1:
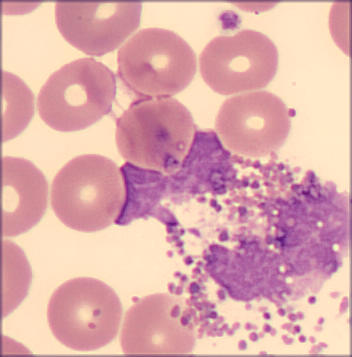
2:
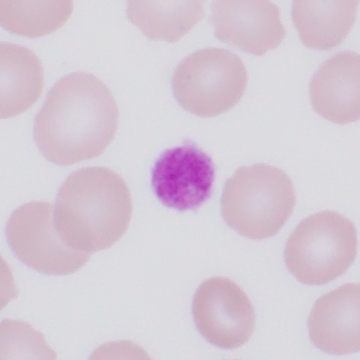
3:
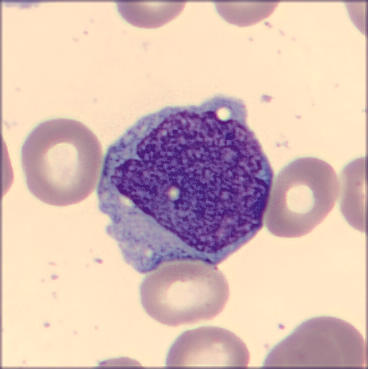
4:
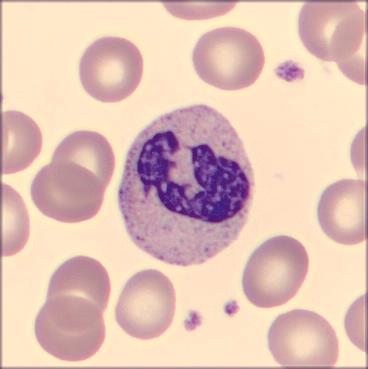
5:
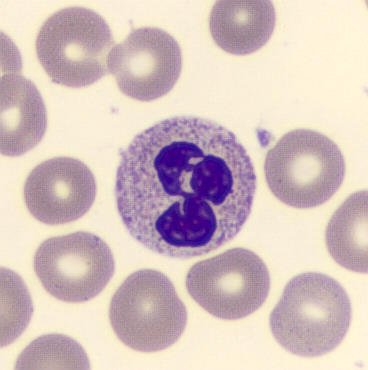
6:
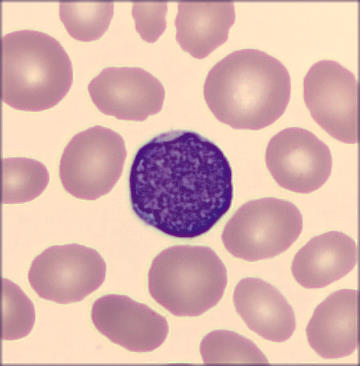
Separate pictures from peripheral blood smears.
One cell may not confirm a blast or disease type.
1: eosinophil
2: giant platelet
3: monoblast
4: neutrophil
5: neutrophil
6: lymphoblast